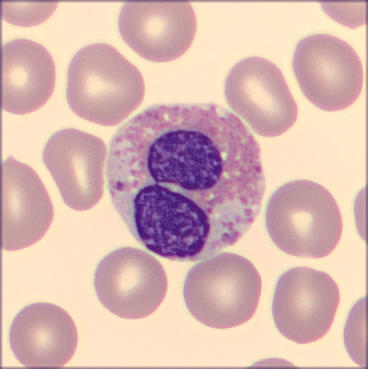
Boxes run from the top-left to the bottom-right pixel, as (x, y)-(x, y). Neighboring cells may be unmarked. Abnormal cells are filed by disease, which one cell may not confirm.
Stained blood film.
(105, 100)-(265, 261): eosinophil